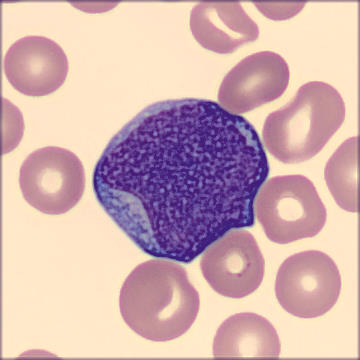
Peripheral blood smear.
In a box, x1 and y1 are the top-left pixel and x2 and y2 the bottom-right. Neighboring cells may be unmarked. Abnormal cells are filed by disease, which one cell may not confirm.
Undifferentiated blast: x1=90 y1=95 x2=270 y2=264